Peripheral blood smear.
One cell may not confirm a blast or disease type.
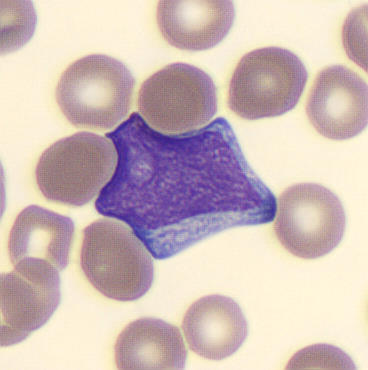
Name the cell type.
The cell is an undifferentiated blast.